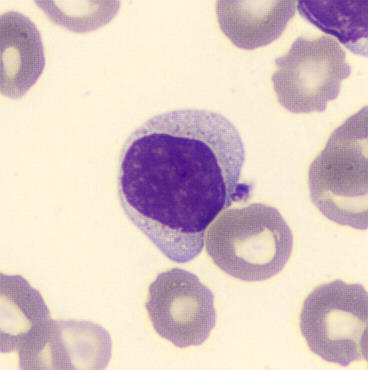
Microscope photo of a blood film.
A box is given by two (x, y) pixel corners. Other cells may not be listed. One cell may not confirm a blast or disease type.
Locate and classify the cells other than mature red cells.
Lymphocyte: (115, 104)-(247, 263)